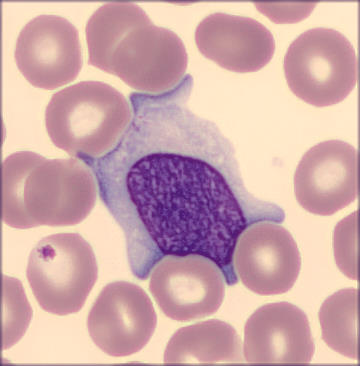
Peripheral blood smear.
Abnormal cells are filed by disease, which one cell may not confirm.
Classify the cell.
The cell is a hyperbasophilic/activated lymphocyte.